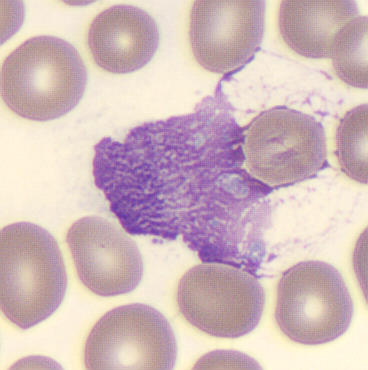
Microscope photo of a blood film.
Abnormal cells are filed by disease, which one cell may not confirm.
Cell type: lysed cell.